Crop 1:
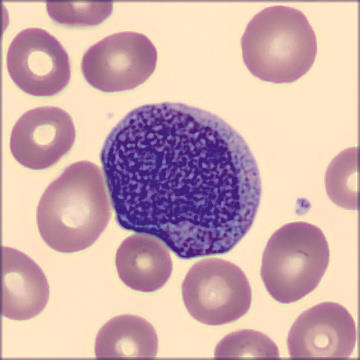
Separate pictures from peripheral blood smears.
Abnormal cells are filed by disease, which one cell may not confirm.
Acute promyelocytic leukemia (AML-M3) cell.
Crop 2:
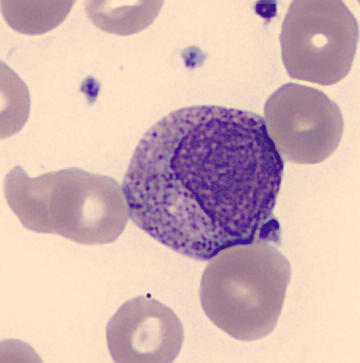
Promyelocyte.
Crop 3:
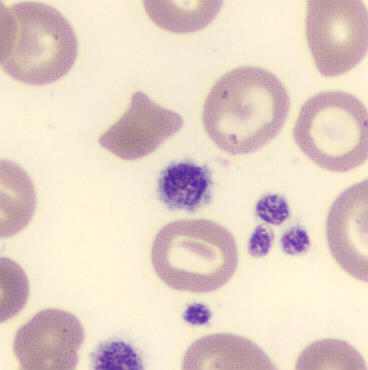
Giant platelet.
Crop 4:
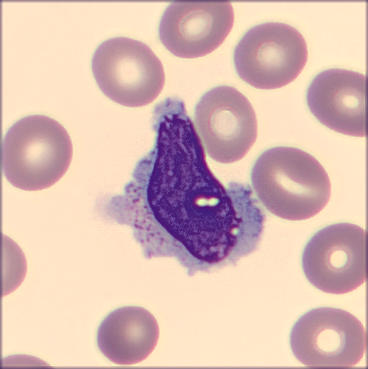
Large granular lymphocyte.